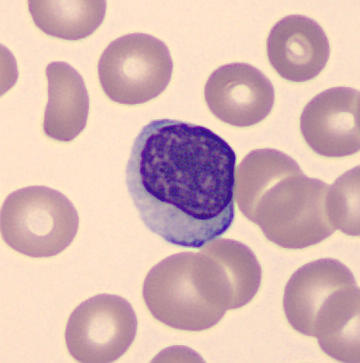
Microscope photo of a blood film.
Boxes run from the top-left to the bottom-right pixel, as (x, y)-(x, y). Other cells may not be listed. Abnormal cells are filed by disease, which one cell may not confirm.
(124, 117)-(236, 247): chronic lymphocytic leukemia cell